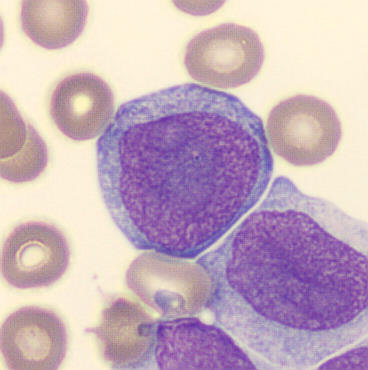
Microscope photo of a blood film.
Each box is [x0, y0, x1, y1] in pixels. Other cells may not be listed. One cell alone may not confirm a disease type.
[93, 80, 273, 261]: monoblast
[199, 178, 368, 367]: monoblast